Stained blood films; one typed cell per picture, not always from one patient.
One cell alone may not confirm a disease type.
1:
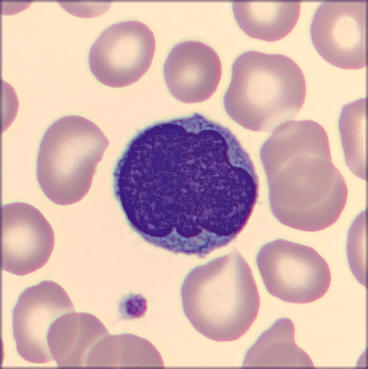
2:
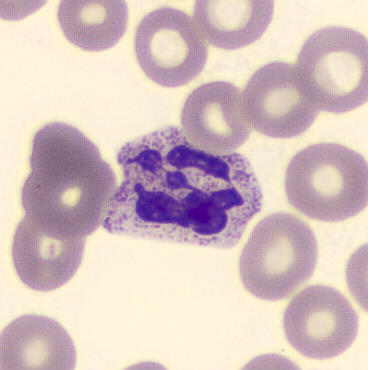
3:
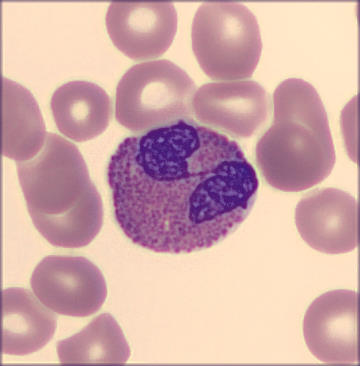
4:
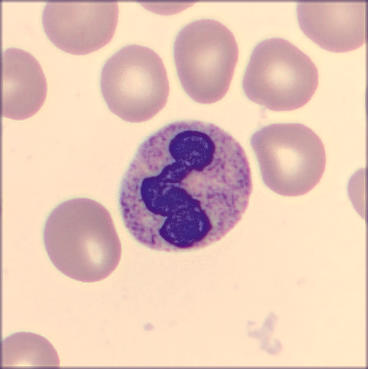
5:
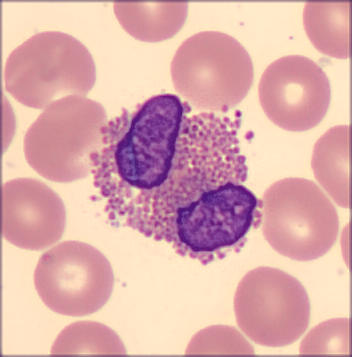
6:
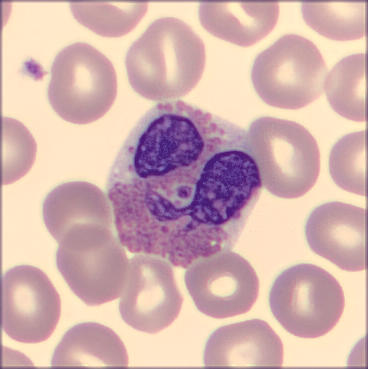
1: Sézary cell
2: neutrophil
3: eosinophil
4: neutrophil
5: eosinophil
6: eosinophil